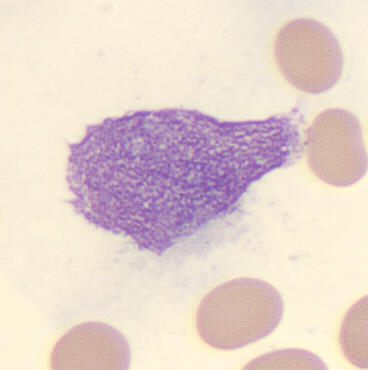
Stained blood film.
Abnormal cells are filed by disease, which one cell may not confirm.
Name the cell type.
This is a lysed cell.